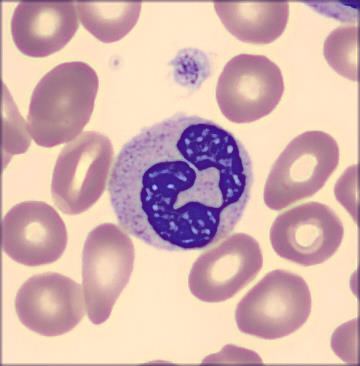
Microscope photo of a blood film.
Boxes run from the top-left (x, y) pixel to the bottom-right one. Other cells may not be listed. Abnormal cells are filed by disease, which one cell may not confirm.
(108, 112) to (254, 255): neutrophil